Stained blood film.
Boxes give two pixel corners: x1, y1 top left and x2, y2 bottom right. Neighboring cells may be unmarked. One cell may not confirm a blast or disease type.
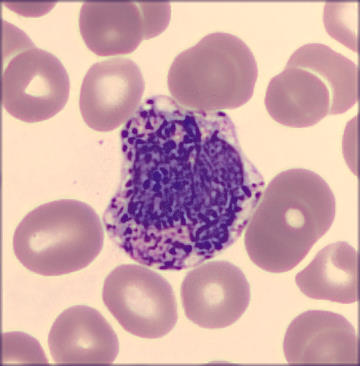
Basophil: x1=101 y1=92 x2=262 y2=272